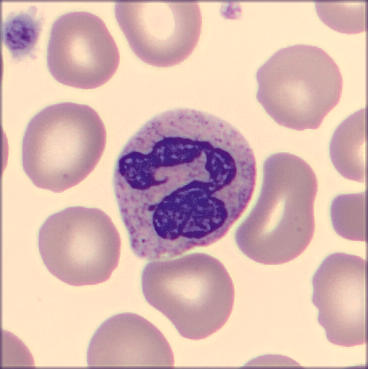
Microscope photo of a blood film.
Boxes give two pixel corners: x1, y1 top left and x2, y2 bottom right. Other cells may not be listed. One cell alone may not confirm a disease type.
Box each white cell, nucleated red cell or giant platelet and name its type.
Neutrophil: x1=112 y1=105 x2=257 y2=259